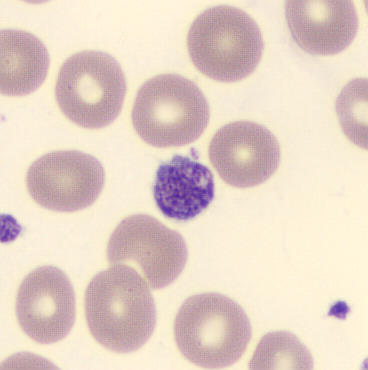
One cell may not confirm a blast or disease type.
Blood smear, cell morphology.
Giant platelet.